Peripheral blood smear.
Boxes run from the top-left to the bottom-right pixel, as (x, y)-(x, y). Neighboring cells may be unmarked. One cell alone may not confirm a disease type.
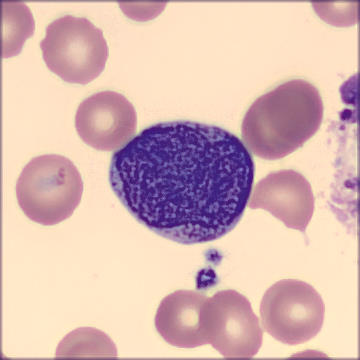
Acute promyelocytic leukemia (AML-M3) cell: (108, 116)-(255, 247)